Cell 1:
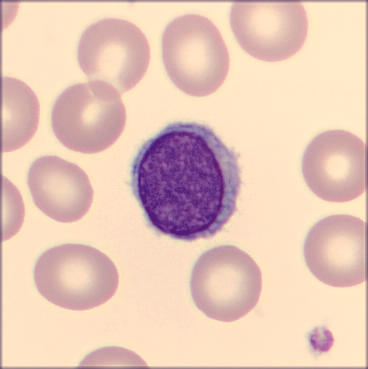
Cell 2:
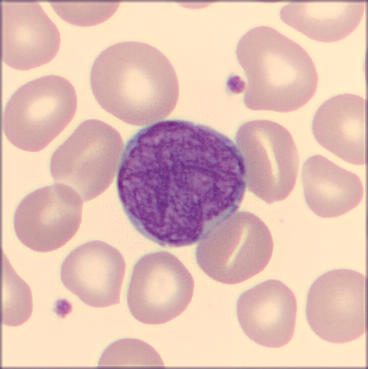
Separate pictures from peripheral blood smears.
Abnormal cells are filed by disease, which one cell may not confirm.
Cell 1: marginal zone lymphoma cell
Cell 2: Sézary cell